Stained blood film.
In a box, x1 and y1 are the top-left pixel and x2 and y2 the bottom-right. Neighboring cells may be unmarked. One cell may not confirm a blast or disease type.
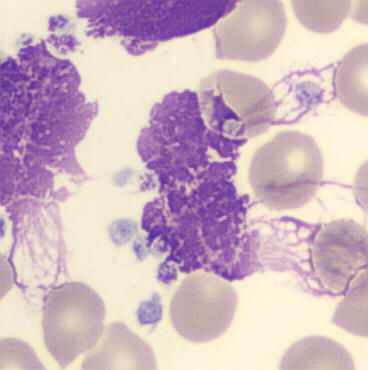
Lysed cell: x1=136 y1=80 x2=267 y2=285